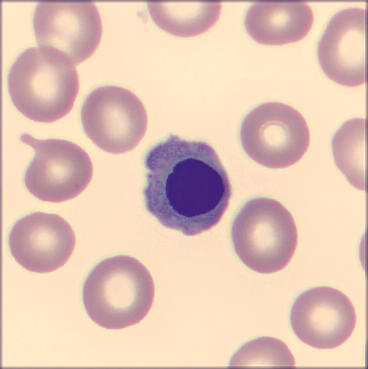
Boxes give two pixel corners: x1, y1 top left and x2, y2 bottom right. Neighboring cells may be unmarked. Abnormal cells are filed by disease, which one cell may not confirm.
Stained blood film.
x1=143 y1=134 x2=231 y2=236: erythroblast